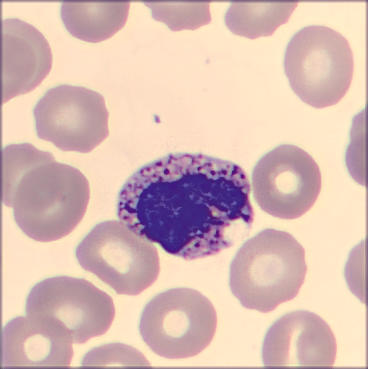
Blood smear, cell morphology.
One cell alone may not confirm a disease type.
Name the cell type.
The cell is a basophil.